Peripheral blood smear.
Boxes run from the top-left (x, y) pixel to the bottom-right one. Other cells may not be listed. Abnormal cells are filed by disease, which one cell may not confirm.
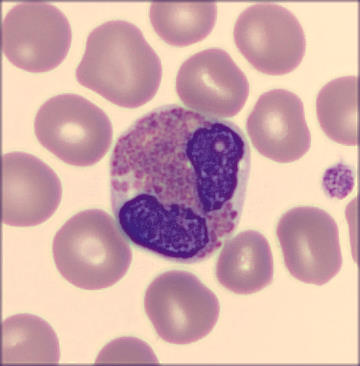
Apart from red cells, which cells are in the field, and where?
Eosinophil: (106, 104) to (251, 263)